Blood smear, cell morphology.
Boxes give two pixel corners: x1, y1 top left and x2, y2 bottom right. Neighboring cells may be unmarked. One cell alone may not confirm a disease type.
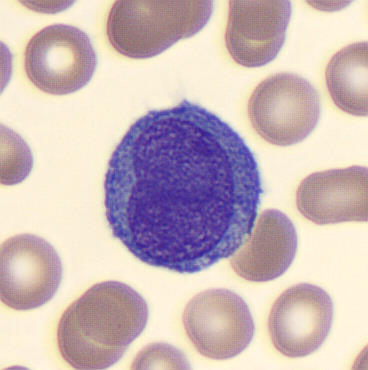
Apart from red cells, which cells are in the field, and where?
Monoblast: x1=98 y1=98 x2=267 y2=277